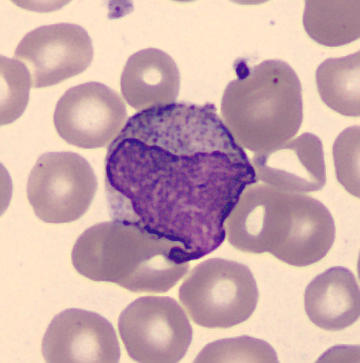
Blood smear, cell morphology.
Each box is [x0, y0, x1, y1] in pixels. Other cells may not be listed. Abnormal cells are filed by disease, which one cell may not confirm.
Myelocyte: [103, 99, 254, 264]